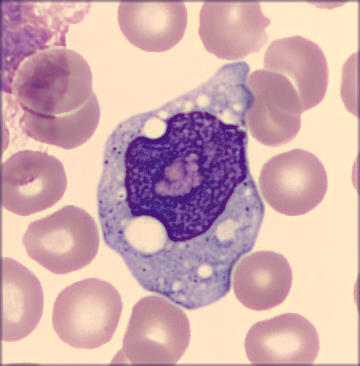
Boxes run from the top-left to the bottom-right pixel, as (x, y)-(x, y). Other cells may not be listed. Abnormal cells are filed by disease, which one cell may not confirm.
Peripheral blood smear.
(95, 66)-(266, 313): monocyte